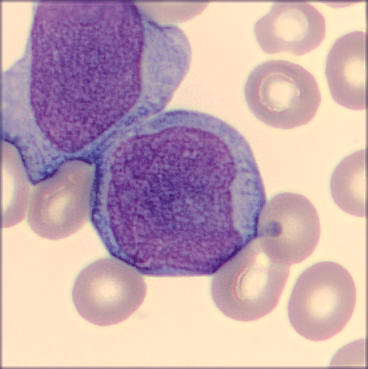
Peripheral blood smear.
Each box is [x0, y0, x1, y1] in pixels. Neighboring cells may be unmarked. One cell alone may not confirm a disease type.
Monoblast: [0, 0, 193, 175]
Monoblast: [88, 106, 266, 278]